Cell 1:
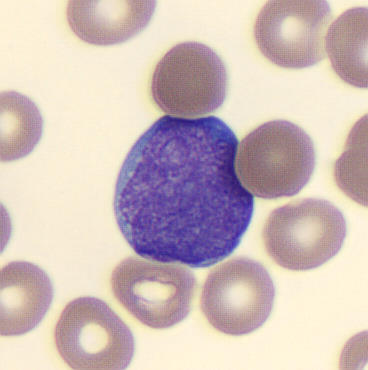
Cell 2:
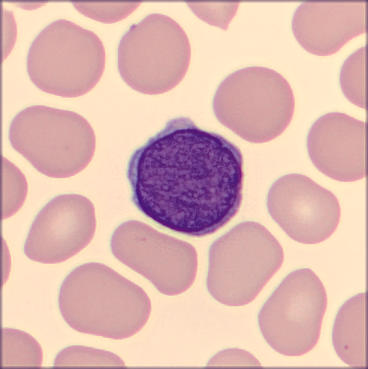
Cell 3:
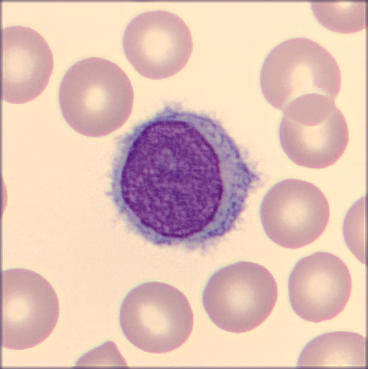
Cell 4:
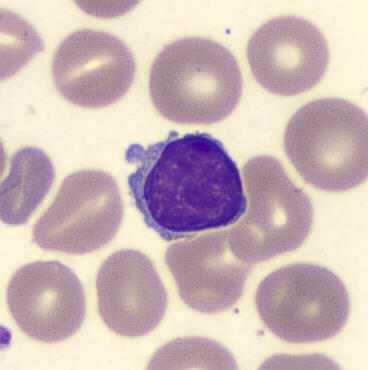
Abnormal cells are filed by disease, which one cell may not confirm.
Stained blood films; one typed cell per picture, not always from one patient.
Cell 1: myeloblast
Cell 2: Sézary cell
Cell 3: marginal zone lymphoma cell
Cell 4: lymphocyte